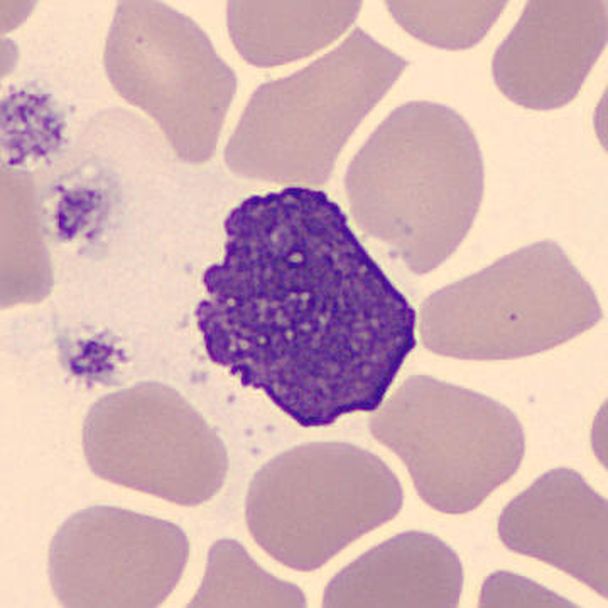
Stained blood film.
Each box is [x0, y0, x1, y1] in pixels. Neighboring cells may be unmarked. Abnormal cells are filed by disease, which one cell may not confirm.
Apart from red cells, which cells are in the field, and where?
Lysed cell: [193, 185, 419, 429]